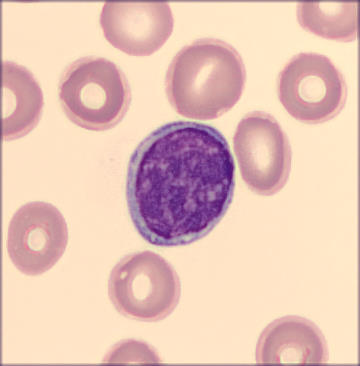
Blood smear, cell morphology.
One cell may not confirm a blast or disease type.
This is a chronic lymphocytic leukemia cell.